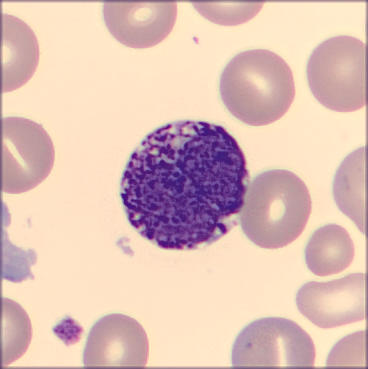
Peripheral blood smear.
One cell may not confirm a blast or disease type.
Classified as a basophil.